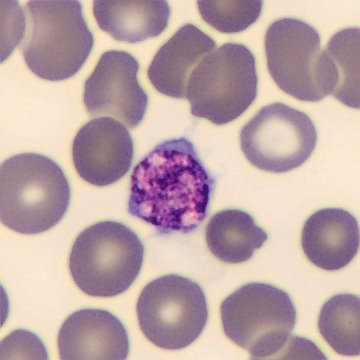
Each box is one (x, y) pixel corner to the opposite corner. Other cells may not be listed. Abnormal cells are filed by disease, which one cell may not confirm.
Peripheral blood smear.
Giant platelet: (125, 134) to (217, 236)